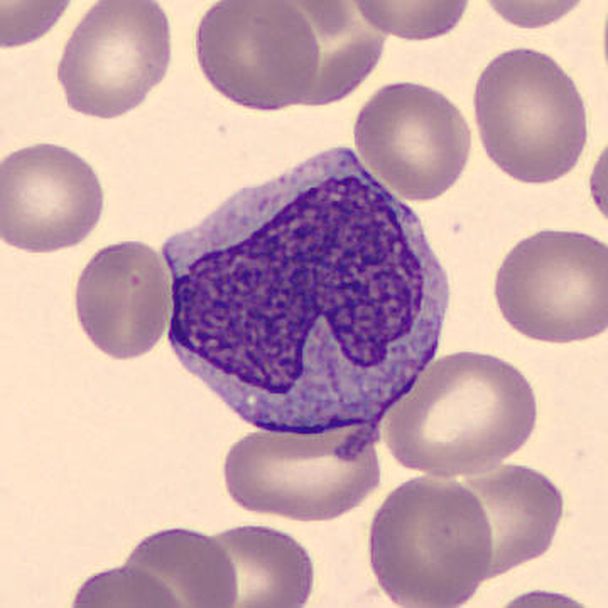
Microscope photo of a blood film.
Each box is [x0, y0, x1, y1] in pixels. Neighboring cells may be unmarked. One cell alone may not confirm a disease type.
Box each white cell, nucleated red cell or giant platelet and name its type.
Monocyte: [158, 145, 454, 445]